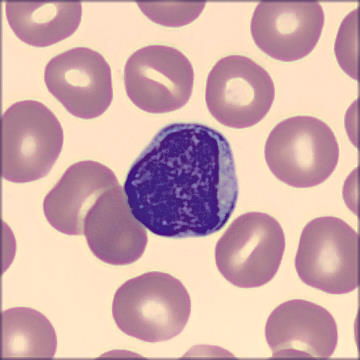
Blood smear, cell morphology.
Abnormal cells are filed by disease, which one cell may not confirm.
Classified as a chronic lymphocytic leukemia cell.